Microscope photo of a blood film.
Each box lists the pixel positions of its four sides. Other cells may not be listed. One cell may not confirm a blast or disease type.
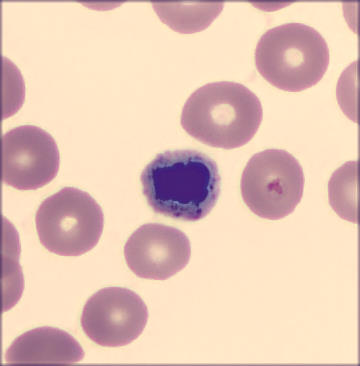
left=137, top=148, right=223, bottom=220: erythroblast